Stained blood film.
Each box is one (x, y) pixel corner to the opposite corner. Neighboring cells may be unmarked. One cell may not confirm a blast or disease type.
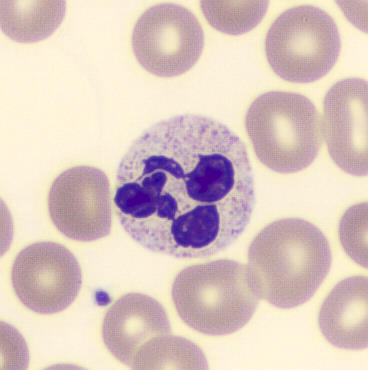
Neutrophil: (113, 112) to (258, 262)